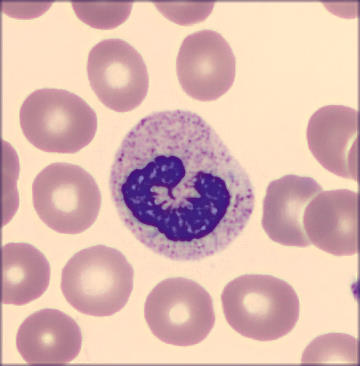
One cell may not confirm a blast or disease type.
Peripheral blood smear.
Cell type: neutrophil.